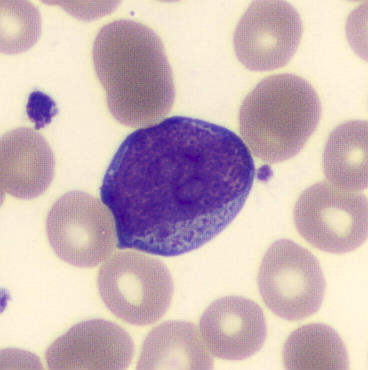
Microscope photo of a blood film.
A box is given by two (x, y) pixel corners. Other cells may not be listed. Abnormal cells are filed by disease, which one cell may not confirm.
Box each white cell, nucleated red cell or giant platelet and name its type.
Myeloblast: (96, 114)-(256, 260)